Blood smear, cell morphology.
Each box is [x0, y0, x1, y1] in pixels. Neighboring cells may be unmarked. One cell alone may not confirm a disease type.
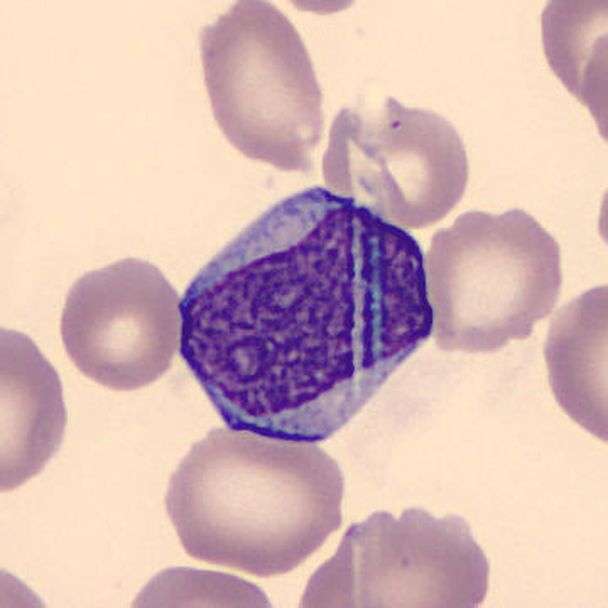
Myeloblast: [175, 185, 433, 445]